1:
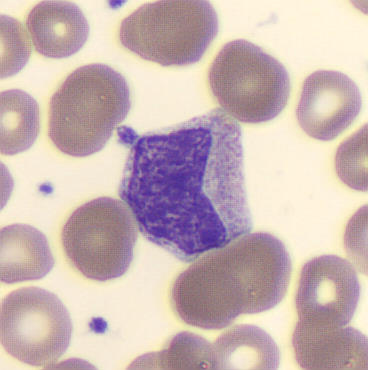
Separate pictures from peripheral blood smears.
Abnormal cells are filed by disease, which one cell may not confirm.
Metamyelocyte.
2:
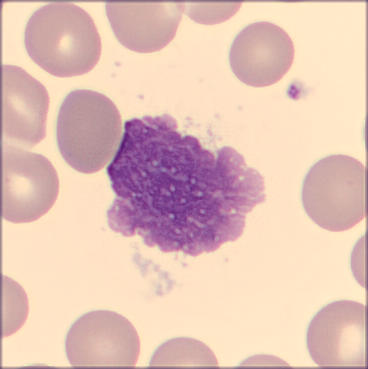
Lysed cell.
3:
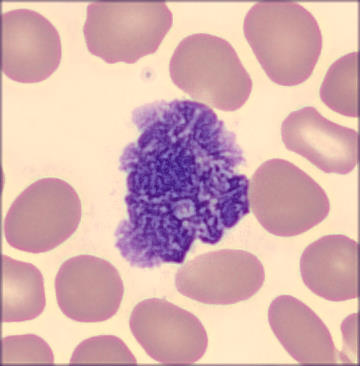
Lysed cell.
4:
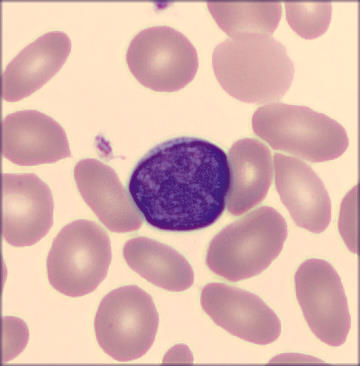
Lymphoblast.
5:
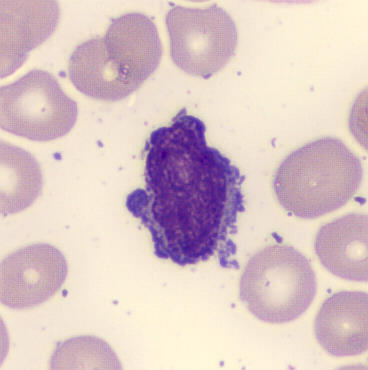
Lymphoblast.
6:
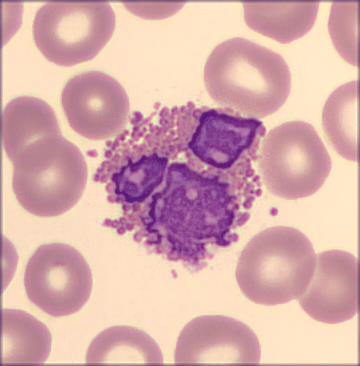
Lysed cell.